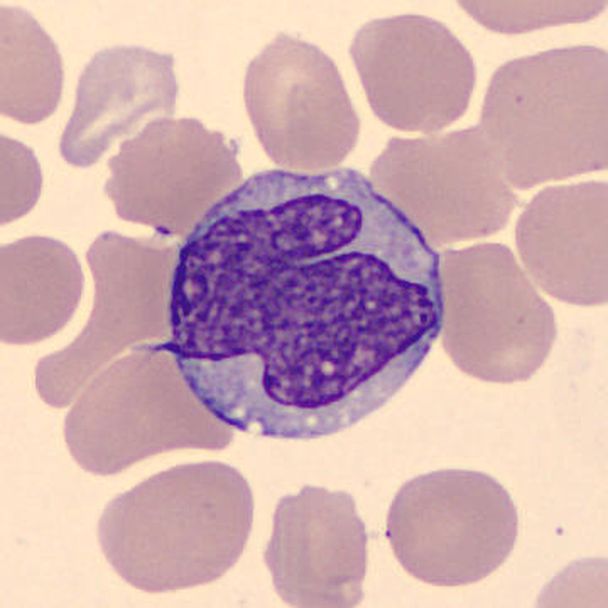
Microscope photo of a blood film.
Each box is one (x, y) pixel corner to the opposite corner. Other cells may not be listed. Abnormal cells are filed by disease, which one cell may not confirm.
(164, 161) to (449, 443): monoblast